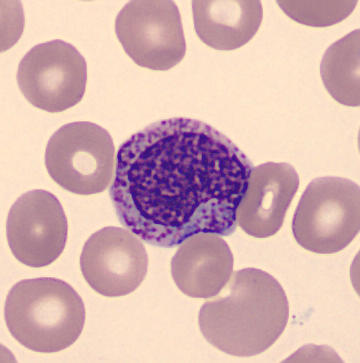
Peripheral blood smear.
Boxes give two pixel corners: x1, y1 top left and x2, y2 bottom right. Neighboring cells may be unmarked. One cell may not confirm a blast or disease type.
Myelocyte: x1=108 y1=115 x2=252 y2=250